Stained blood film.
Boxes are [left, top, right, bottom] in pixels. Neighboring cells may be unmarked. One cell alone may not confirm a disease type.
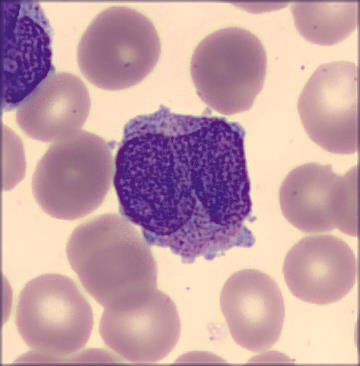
[112, 105, 255, 262]: acute promyelocytic leukemia (AML-M3) cell